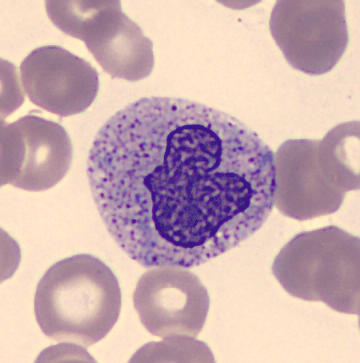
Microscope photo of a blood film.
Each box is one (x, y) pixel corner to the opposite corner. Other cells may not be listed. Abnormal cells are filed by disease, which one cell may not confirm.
(83, 93) to (277, 271): metamyelocyte